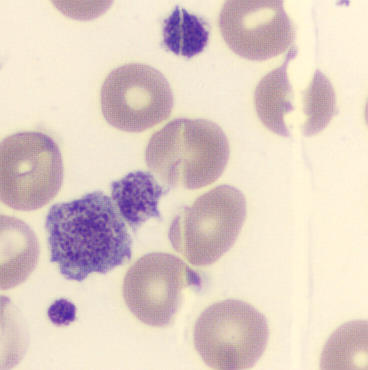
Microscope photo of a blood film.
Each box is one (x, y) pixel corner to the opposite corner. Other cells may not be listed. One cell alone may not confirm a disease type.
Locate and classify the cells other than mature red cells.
Giant platelet: (21, 180) to (127, 285)